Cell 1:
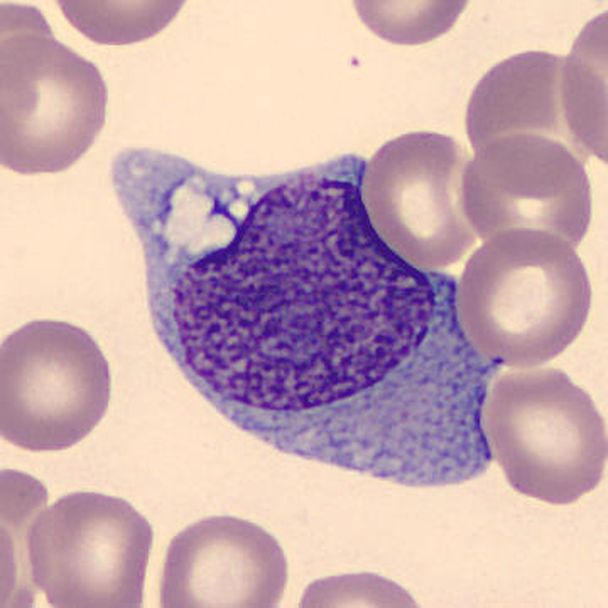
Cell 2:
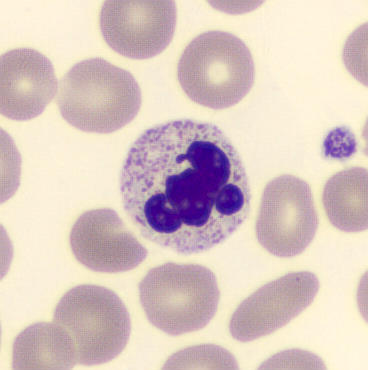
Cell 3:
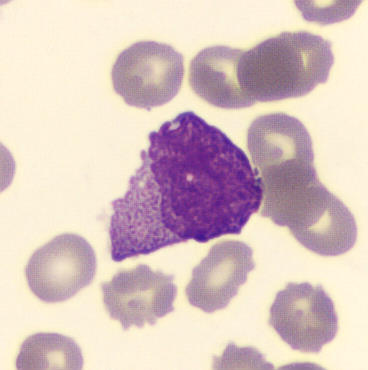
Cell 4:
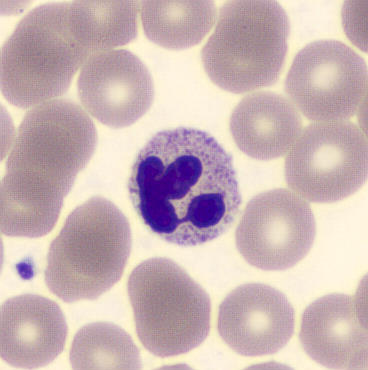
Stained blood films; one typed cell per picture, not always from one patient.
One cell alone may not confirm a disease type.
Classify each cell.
Cell 1: monoblast
Cell 2: neutrophil
Cell 3: acute promyelocytic leukemia (AML-M3) cell
Cell 4: neutrophil